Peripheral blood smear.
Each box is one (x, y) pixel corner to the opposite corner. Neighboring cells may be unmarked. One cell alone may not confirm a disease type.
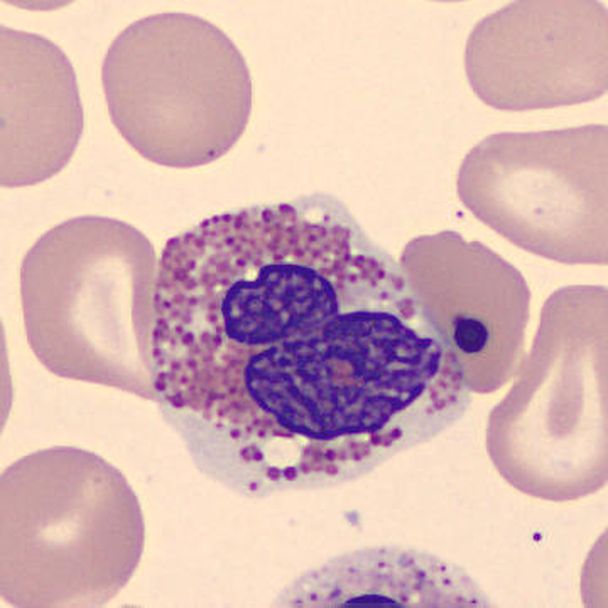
Eosinophil: (140, 192) to (470, 495)